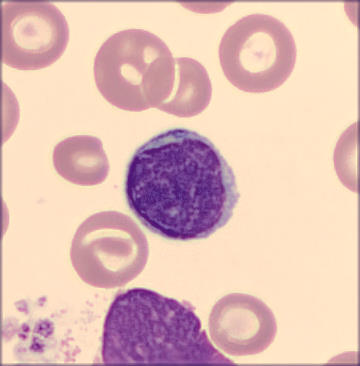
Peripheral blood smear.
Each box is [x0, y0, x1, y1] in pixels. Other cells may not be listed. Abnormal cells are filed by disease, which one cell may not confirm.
Lysed cell: [97, 282, 187, 366]
Chronic lymphocytic leukemia cell: [123, 125, 239, 242]